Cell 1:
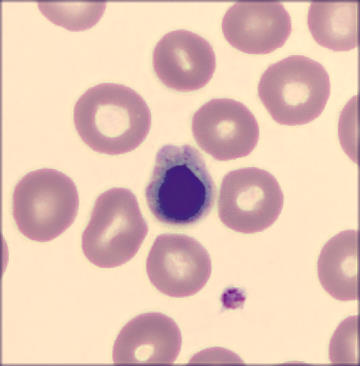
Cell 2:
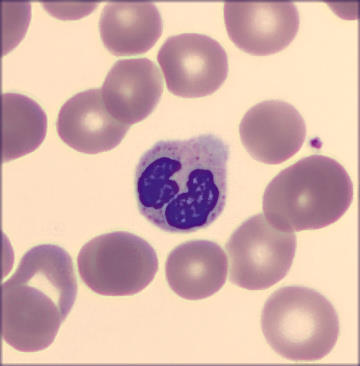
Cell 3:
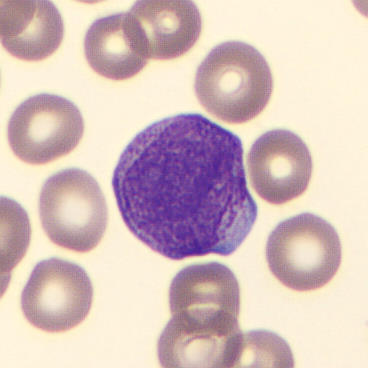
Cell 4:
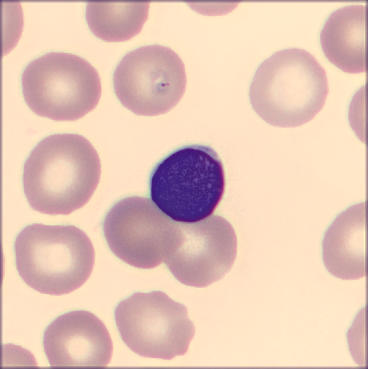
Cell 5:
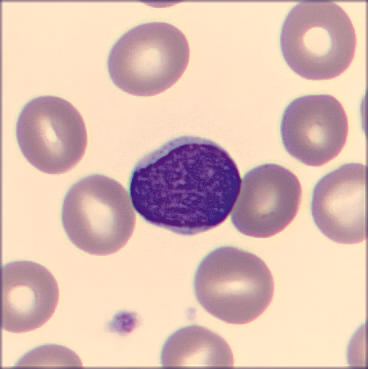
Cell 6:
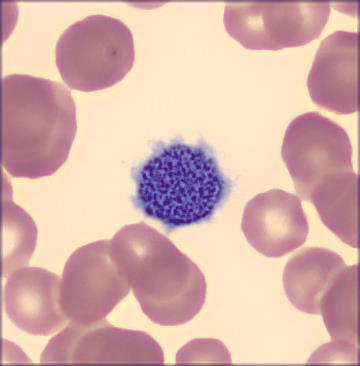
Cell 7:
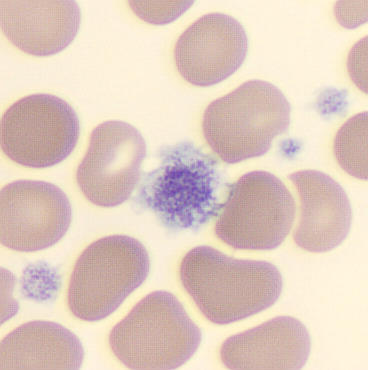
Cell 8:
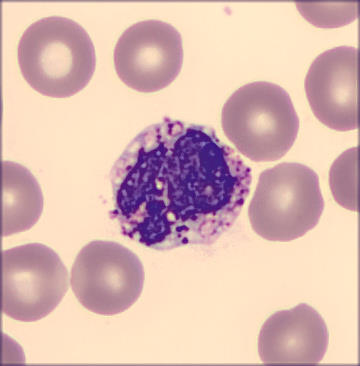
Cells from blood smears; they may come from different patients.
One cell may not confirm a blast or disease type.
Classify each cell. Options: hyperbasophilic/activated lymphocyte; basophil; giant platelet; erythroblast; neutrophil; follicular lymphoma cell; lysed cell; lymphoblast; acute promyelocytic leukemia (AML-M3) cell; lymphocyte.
Cell 1: erythroblast
Cell 2: neutrophil
Cell 3: acute promyelocytic leukemia (AML-M3) cell
Cell 4: follicular lymphoma cell
Cell 5: lymphoblast
Cell 6: giant platelet
Cell 7: giant platelet
Cell 8: basophil